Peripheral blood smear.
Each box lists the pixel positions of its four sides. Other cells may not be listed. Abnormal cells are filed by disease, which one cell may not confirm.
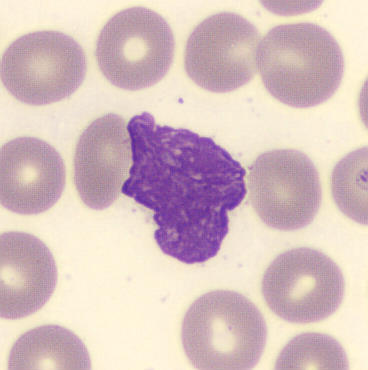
left=120, top=114, right=248, bottom=265: lysed cell